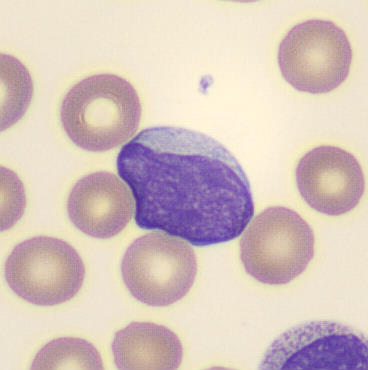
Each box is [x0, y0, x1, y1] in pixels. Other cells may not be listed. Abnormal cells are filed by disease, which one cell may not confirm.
Blood smear, cell morphology.
[115, 122, 257, 249]: undifferentiated blast